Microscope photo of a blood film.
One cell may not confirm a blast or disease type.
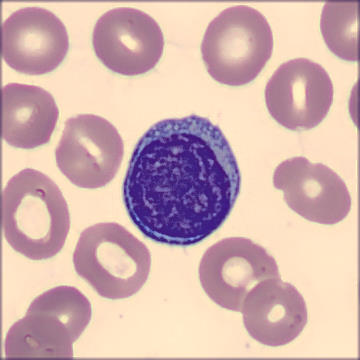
Cell type: mantle cell lymphoma cell.